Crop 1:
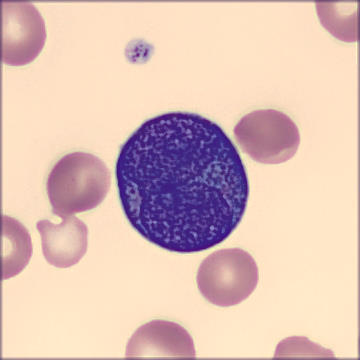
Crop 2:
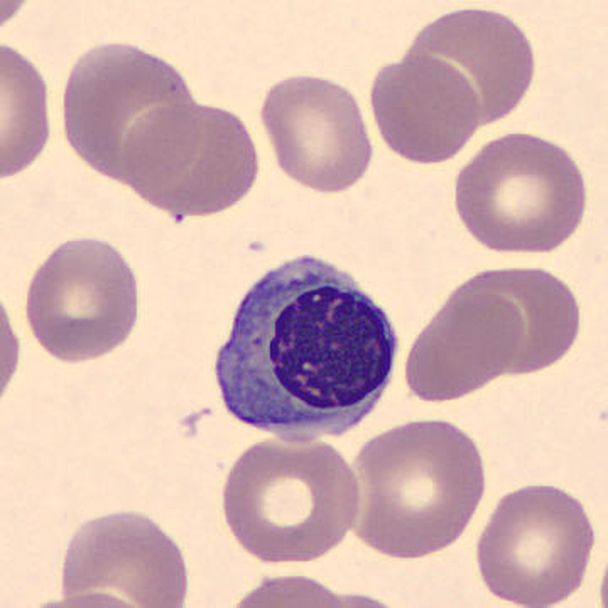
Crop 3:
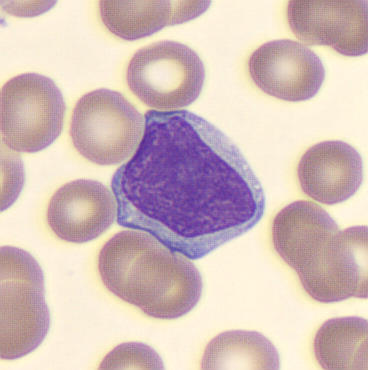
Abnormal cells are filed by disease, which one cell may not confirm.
Stained blood films; one typed cell per picture, not always from one patient.
Crop 1: acute promyelocytic leukemia (AML-M3) cell
Crop 2: erythroblast
Crop 3: lymphoblast